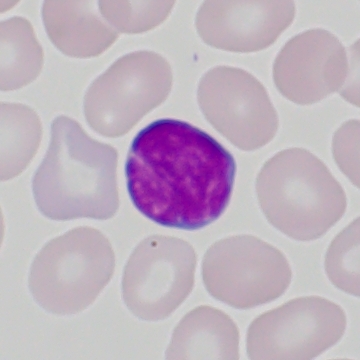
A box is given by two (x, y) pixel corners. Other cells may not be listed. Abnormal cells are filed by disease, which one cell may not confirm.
Blood smear, cell morphology.
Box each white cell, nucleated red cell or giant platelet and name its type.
Follicular lymphoma cell: (121, 113)-(238, 234)